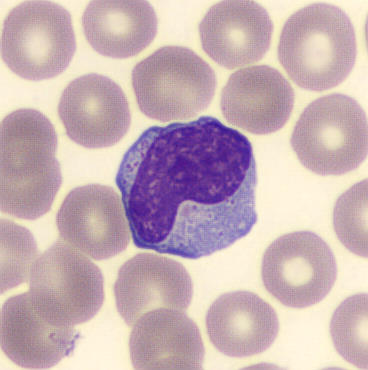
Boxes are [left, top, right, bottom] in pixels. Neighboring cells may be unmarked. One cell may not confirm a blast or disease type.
Blood smear, cell morphology.
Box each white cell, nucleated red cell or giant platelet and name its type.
Hyperbasophilic/activated lymphocyte: [114, 114, 262, 262]